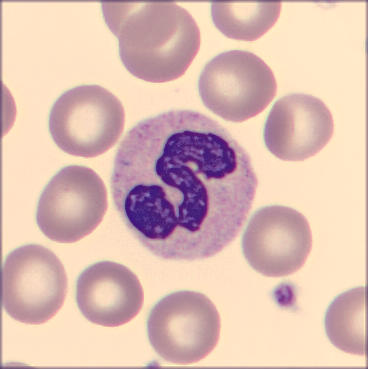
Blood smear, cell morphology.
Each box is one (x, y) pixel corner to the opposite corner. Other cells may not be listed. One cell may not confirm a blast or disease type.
Neutrophil: (109, 106) to (256, 261)